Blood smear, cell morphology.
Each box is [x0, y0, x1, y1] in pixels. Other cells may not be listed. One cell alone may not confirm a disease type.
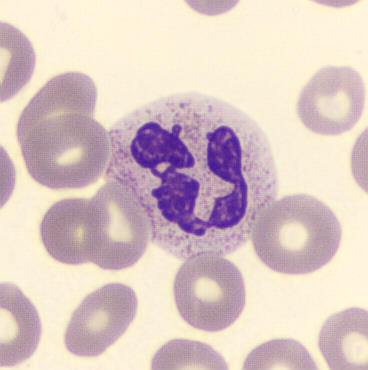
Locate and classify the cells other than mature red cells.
Neutrophil: [103, 89, 281, 261]